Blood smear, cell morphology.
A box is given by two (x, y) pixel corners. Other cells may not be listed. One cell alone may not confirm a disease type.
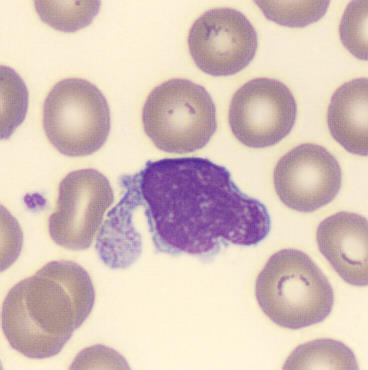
(103, 152)-(269, 263): large granular lymphocyte